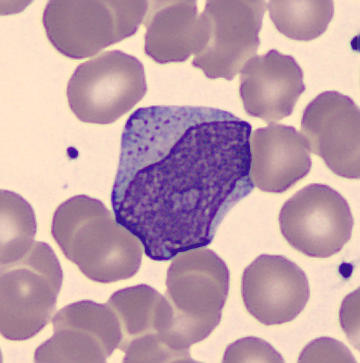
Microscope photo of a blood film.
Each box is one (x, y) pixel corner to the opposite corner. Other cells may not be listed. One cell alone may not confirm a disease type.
Large granular lymphocyte: (110, 100) to (254, 256)